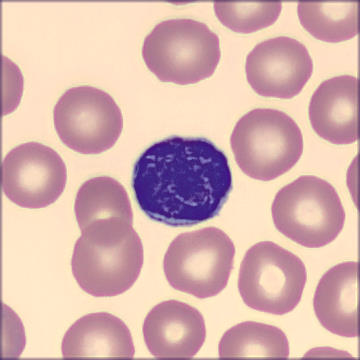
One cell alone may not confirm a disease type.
Microscope photo of a blood film.
The cell is a chronic lymphocytic leukemia cell.